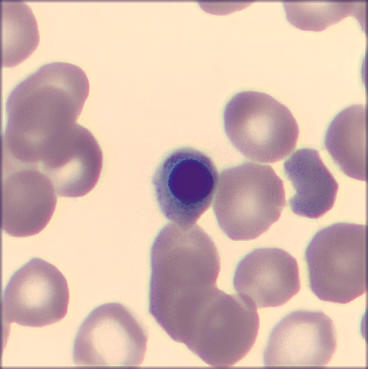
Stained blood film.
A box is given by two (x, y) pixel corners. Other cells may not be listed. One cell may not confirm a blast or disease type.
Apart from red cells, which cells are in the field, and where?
Erythroblast: (150, 147)-(220, 224)